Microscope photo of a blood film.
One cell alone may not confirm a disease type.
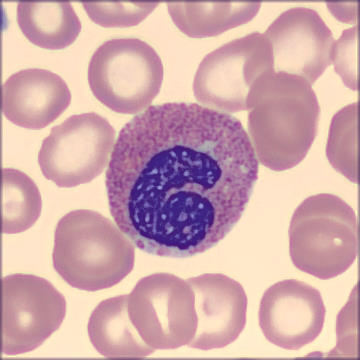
Classified as an eosinophil.